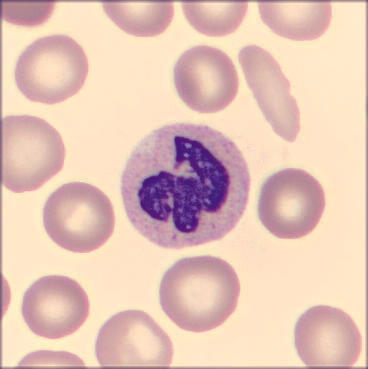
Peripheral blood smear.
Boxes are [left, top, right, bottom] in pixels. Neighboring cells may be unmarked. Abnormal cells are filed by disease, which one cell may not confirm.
Neutrophil: [119, 121, 252, 252]